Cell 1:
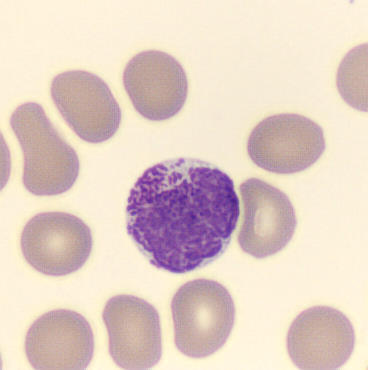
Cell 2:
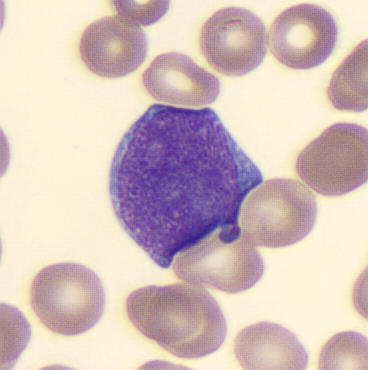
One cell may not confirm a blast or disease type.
Separate pictures from peripheral blood smears.
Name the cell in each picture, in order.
Cell 1: basophil
Cell 2: myeloblast